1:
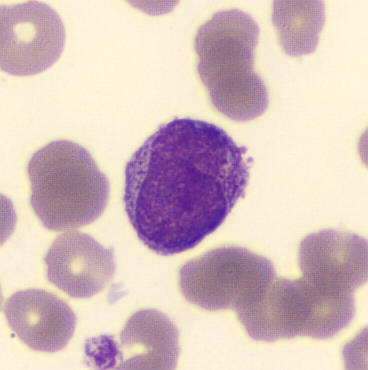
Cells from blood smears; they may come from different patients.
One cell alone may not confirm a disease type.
Acute promyelocytic leukemia (AML-M3) cell.
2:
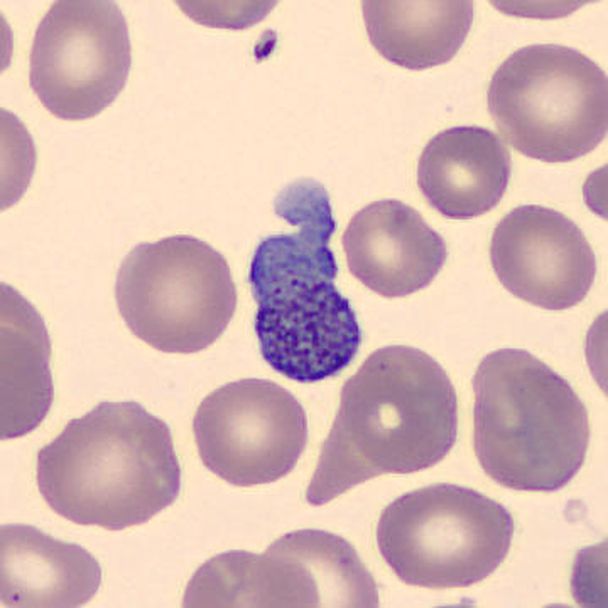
Giant platelet.